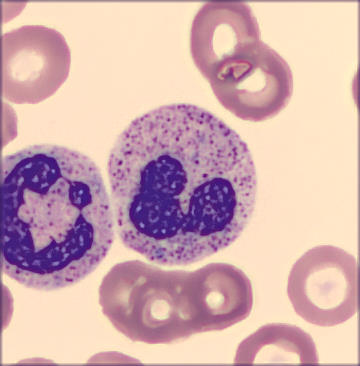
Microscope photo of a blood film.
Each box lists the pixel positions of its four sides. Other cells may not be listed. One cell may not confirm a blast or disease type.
Neutrophil: left=0, top=142, right=114, bottom=291
Neutrophil: left=106, top=102, right=257, bottom=268